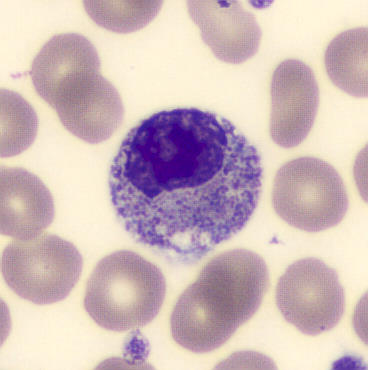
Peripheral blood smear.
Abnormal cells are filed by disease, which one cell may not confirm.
Classified as a myelocyte.